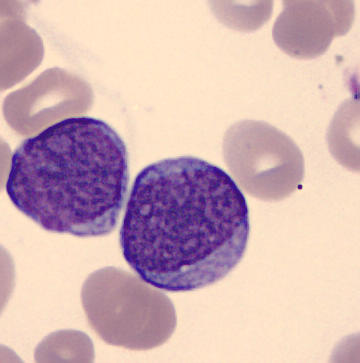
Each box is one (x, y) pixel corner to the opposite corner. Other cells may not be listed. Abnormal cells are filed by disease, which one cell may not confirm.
Peripheral blood smear.
Lymphoblast: (5, 114) to (130, 238)
Lymphoblast: (118, 153) to (252, 294)